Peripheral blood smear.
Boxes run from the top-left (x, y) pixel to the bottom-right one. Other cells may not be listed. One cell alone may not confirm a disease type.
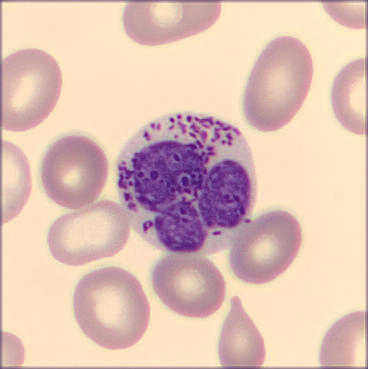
Basophil: (114, 107) to (256, 255)